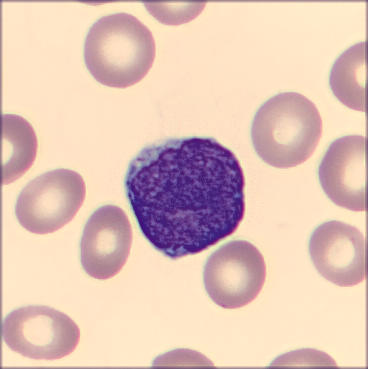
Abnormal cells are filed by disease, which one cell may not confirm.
Peripheral blood smear.
Classified as a lymphoblast.